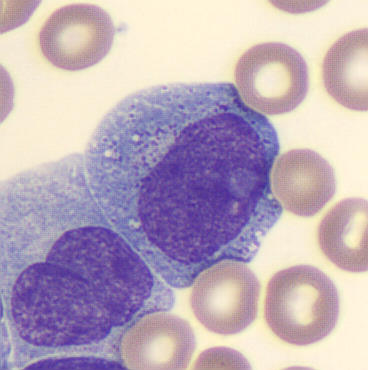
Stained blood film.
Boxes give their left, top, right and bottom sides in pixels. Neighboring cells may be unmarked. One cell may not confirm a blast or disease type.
left=2, top=159, right=174, bottom=368: monoblast
left=85, top=75, right=287, bottom=287: monoblast